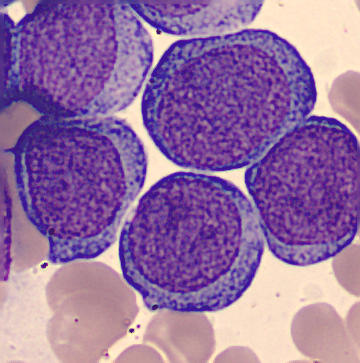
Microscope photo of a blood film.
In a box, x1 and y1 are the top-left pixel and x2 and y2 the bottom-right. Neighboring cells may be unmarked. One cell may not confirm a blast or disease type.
4 cells are marked: monoblast (4).
x1=7 y1=109 x2=145 y2=261: monoblast
x1=117 y1=169 x2=265 y2=314: monoblast
x1=139 y1=27 x2=316 y2=174: monoblast
x1=245 y1=117 x2=359 y2=267: monoblast